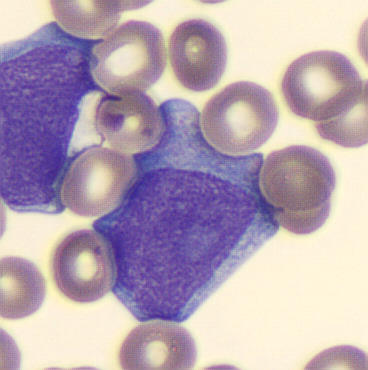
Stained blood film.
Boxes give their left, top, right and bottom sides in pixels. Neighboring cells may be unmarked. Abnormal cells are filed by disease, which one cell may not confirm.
Myeloblast: left=1, top=33, right=103, bottom=205
Myeloblast: left=93, top=96, right=283, bottom=328